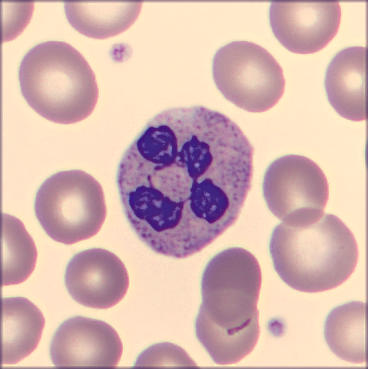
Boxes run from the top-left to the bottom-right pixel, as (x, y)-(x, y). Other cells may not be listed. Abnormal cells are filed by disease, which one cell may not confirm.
Stained blood film.
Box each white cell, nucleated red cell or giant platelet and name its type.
Neutrophil: (114, 103)-(254, 259)